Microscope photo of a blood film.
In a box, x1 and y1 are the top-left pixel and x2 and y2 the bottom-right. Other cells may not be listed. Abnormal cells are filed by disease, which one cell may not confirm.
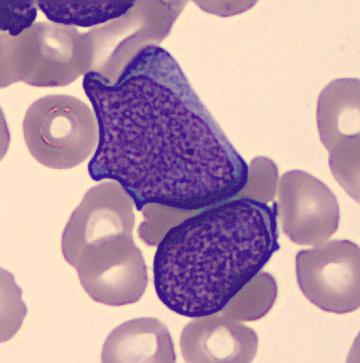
Myeloblast: x1=82 y1=43 x2=246 y2=238
Myeloblast: x1=150 y1=198 x2=280 y2=320